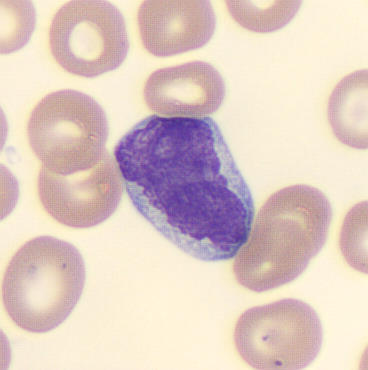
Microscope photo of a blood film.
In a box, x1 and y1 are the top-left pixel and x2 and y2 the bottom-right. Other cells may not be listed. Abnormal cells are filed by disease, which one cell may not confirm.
x1=107 y1=107 x2=256 y2=266: lymphoblast